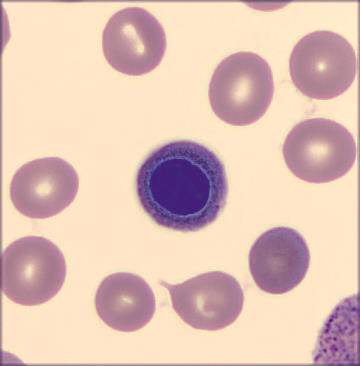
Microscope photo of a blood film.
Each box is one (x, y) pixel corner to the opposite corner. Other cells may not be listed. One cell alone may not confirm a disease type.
Erythroblast: (134, 138) to (230, 232)